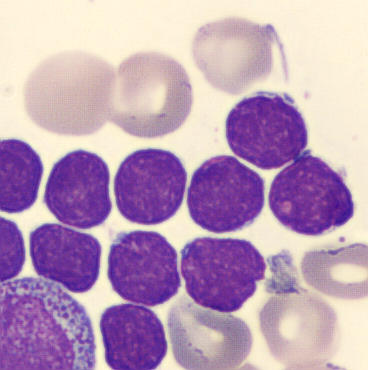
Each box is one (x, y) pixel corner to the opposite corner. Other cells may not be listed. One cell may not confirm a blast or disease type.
Peripheral blood smear.
10 cells are marked: follicular lymphoma cell (9) and promyelocyte (1).
(0, 265) to (86, 364): promyelocyte
(30, 134) to (115, 226): follicular lymphoma cell
(32, 205) to (97, 289): follicular lymphoma cell
(91, 286) to (166, 368): follicular lymphoma cell
(107, 236) to (168, 303): follicular lymphoma cell
(110, 136) to (187, 226): follicular lymphoma cell
(178, 233) to (285, 310): follicular lymphoma cell
(187, 154) to (263, 232): follicular lymphoma cell
(223, 90) to (308, 169): follicular lymphoma cell
(268, 152) to (353, 236): follicular lymphoma cell